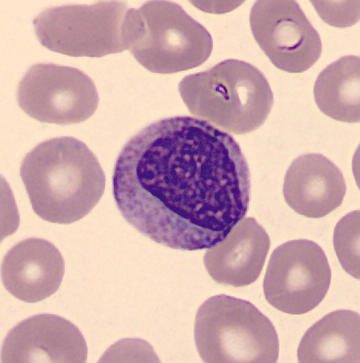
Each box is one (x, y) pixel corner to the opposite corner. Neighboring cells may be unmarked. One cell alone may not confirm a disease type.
Blood smear, cell morphology.
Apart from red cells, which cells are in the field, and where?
Myelocyte: (110, 114) to (252, 253)